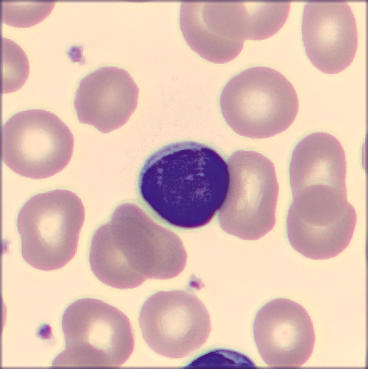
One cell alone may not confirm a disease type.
Microscope photo of a blood film.
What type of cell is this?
This is a chronic lymphocytic leukemia cell.